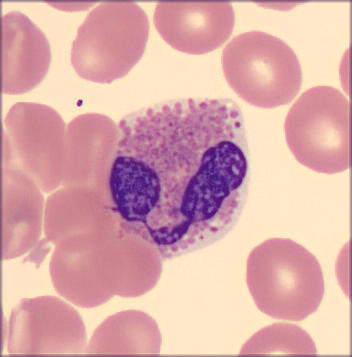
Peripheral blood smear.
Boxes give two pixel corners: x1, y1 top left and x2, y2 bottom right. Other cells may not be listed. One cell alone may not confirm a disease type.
Eosinophil: x1=106 y1=96 x2=253 y2=260